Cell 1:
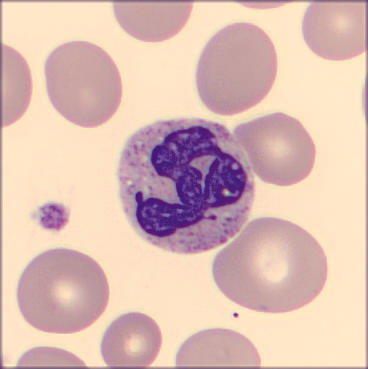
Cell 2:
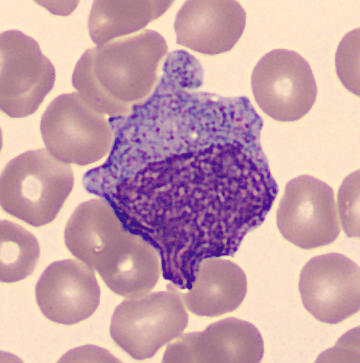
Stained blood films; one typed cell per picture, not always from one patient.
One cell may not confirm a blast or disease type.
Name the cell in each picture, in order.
Cell 1: neutrophil
Cell 2: monocyte